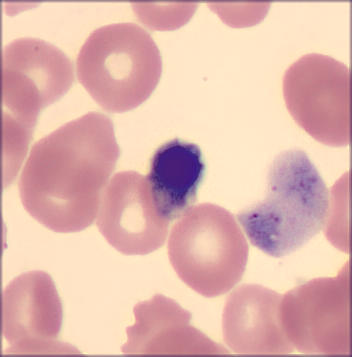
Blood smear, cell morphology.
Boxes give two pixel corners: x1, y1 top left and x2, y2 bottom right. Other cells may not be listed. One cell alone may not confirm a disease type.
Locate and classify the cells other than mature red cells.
Erythroblast: x1=149 y1=136 x2=205 y2=216